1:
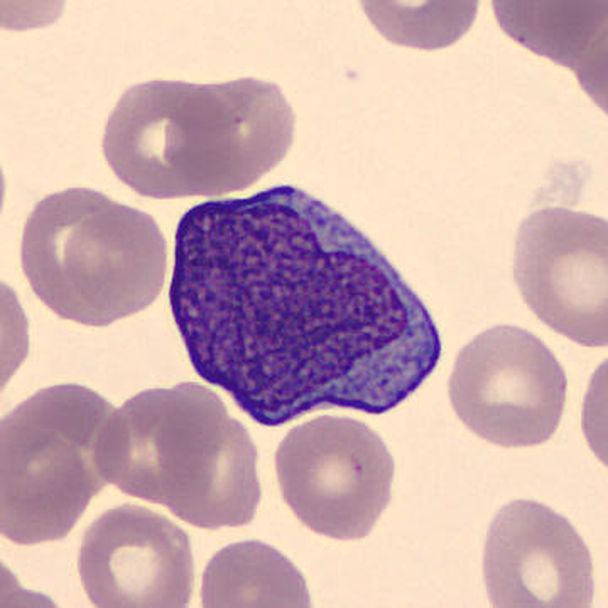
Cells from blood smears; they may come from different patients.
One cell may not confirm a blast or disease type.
Myeloblast.
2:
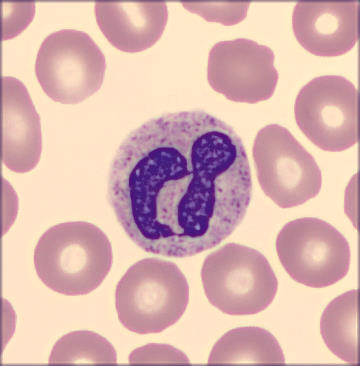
Neutrophil.
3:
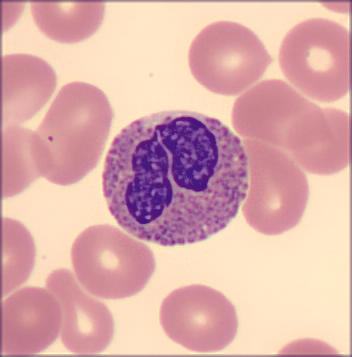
Eosinophil.
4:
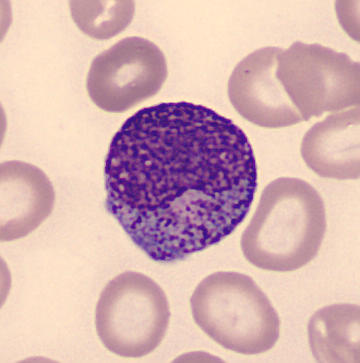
Promyelocyte.
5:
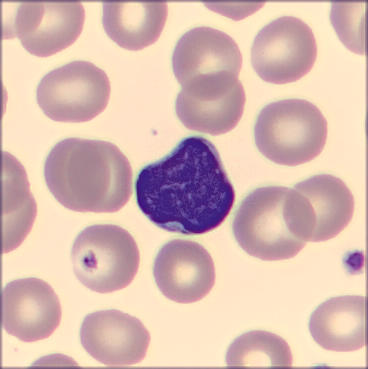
Chronic lymphocytic leukemia cell.
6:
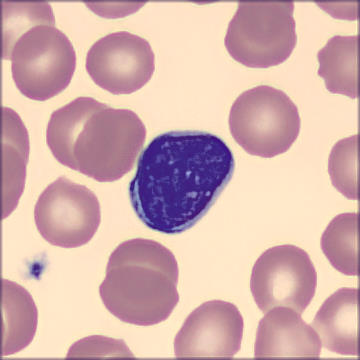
Chronic lymphocytic leukemia cell.